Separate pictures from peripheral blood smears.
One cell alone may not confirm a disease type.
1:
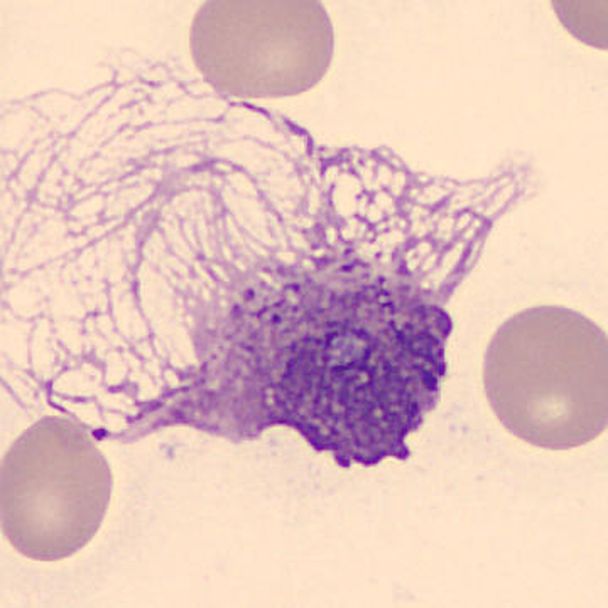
Lysed cell.
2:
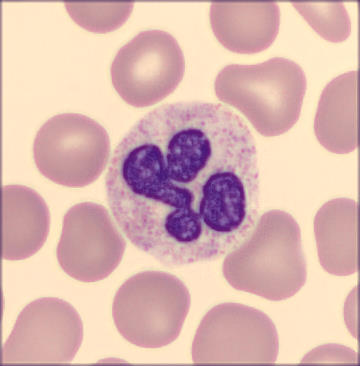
Neutrophil.
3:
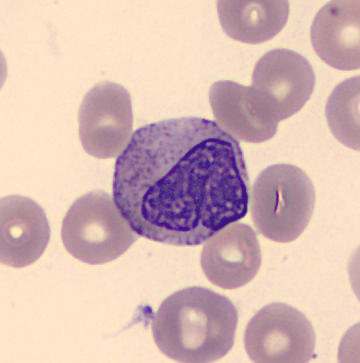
Metamyelocyte.